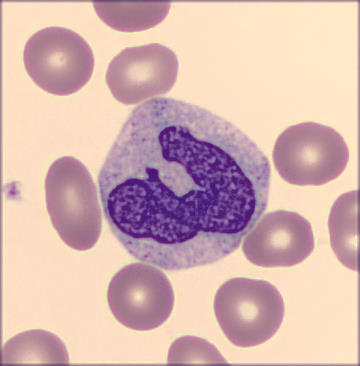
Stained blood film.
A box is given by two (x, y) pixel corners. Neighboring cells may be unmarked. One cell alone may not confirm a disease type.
(95, 97)-(270, 273): monocyte